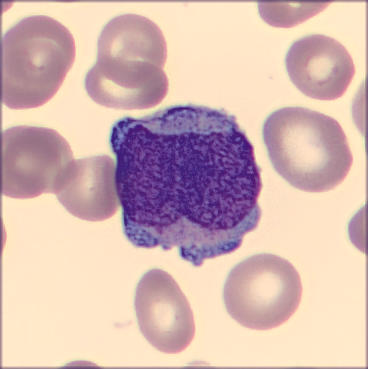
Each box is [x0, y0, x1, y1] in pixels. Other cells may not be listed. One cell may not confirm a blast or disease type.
Blood smear, cell morphology.
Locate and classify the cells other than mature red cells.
Acute promyelocytic leukemia (AML-M3) cell: [109, 102, 263, 266]